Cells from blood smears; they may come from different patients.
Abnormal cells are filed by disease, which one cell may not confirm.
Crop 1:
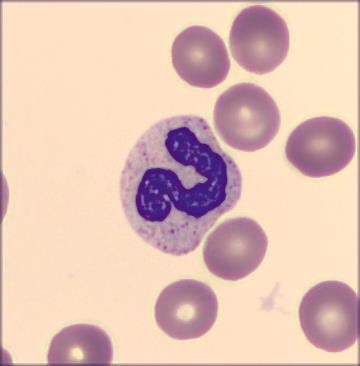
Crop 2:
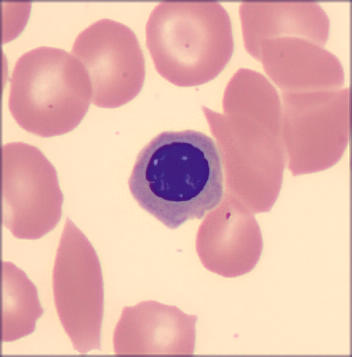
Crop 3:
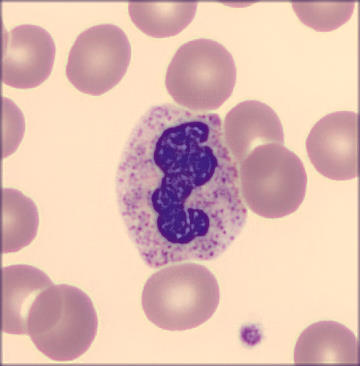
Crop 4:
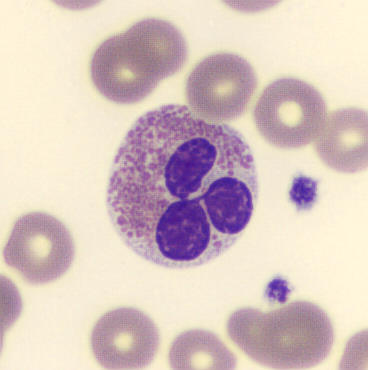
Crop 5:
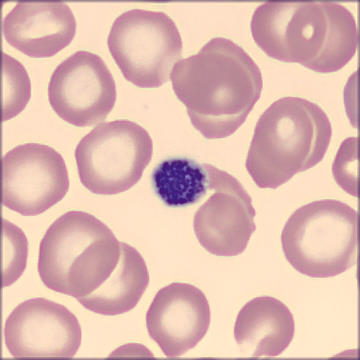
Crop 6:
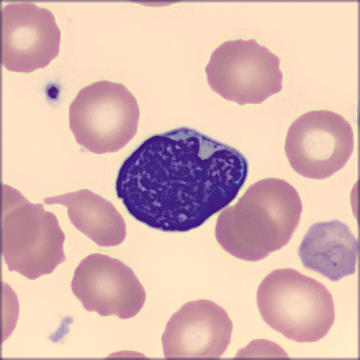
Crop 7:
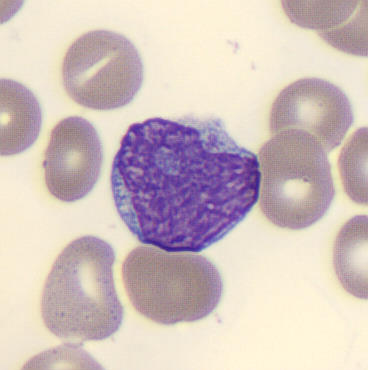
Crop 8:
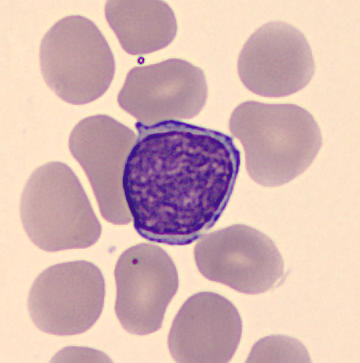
Crop 1: neutrophil
Crop 2: erythroblast
Crop 3: neutrophil
Crop 4: eosinophil
Crop 5: giant platelet
Crop 6: undifferentiated blast
Crop 7: myeloblast
Crop 8: chronic lymphocytic leukemia cell